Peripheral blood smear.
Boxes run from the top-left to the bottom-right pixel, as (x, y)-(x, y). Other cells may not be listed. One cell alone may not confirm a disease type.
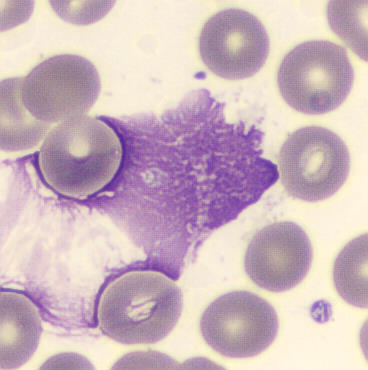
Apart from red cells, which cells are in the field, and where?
Lysed cell: (24, 98)-(269, 294)